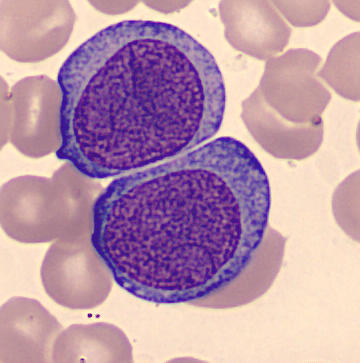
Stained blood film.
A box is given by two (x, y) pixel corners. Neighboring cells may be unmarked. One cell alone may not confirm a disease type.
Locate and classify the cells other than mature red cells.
Monoblast: (23, 15)-(203, 150)
Monoblast: (90, 137)-(281, 310)